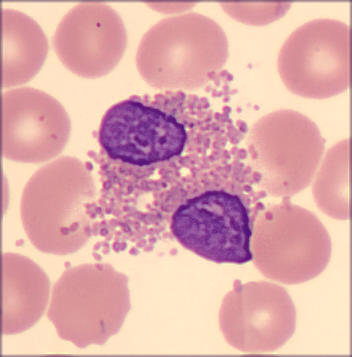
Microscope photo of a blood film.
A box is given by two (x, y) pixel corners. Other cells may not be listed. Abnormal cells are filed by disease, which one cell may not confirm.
Eosinophil: (88, 76)-(258, 266)